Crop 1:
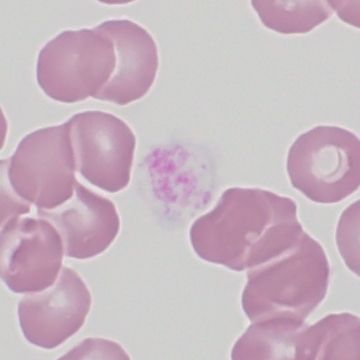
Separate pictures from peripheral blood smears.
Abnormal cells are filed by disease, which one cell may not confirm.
Giant platelet.
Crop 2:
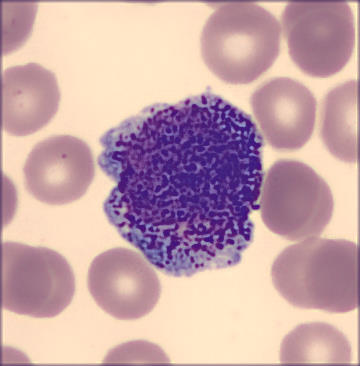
Acute promyelocytic leukemia (AML-M3) cell.